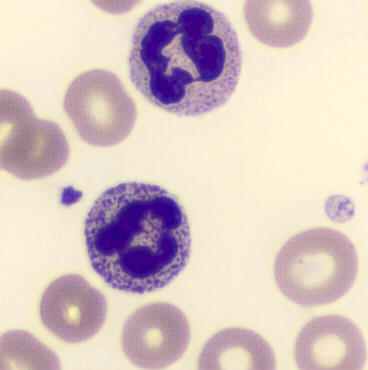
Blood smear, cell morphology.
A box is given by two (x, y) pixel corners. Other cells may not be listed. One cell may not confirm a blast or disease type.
Neutrophil: (82, 177)-(193, 295)
Neutrophil: (127, 0)-(243, 119)